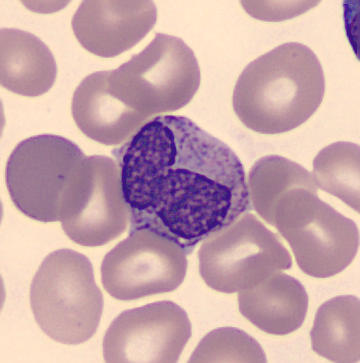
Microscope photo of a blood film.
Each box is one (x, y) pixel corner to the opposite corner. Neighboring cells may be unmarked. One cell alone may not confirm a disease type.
Metamyelocyte: (116, 112) to (248, 252)